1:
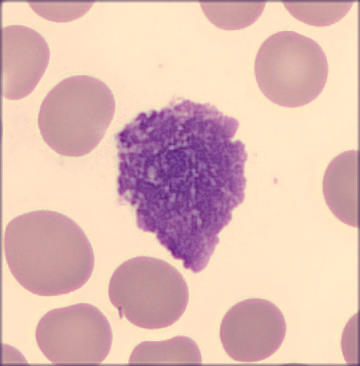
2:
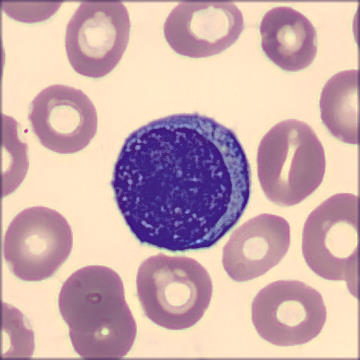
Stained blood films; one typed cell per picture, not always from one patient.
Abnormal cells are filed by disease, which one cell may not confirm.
1: lysed cell
2: mantle cell lymphoma cell